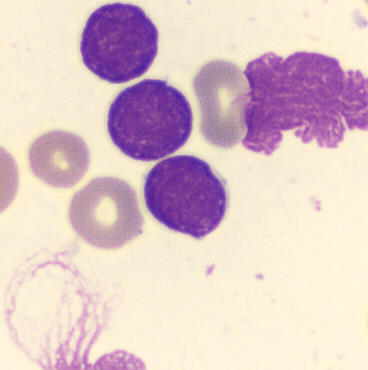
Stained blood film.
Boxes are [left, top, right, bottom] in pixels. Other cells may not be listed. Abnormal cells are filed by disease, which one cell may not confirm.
[79, 0, 159, 83]: follicular lymphoma cell
[103, 77, 195, 162]: follicular lymphoma cell
[140, 152, 230, 240]: follicular lymphoma cell
[231, 51, 368, 155]: lysed cell
4 cells are marked: follicular lymphoma cell (3) and lysed cell (1).